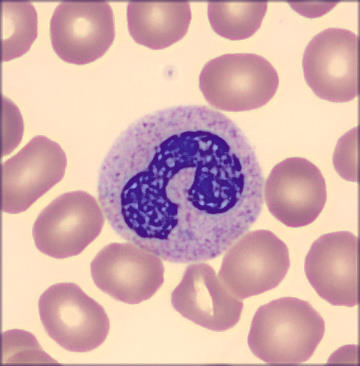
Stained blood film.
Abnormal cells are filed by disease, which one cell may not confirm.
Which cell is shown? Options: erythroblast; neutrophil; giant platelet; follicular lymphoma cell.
This is a neutrophil.